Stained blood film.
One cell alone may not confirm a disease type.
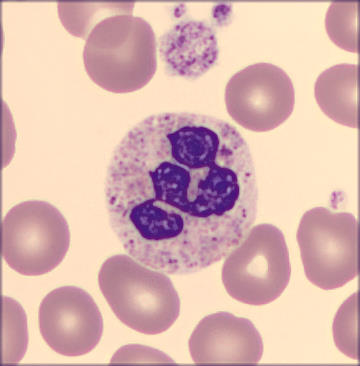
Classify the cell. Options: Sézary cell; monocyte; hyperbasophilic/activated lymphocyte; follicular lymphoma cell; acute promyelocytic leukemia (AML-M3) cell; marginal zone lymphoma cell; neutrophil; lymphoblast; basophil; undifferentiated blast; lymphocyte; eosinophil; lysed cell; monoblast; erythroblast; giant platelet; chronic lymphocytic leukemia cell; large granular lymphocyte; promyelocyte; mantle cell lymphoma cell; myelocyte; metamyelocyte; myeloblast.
Neutrophil.